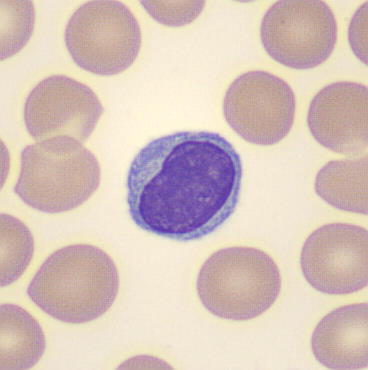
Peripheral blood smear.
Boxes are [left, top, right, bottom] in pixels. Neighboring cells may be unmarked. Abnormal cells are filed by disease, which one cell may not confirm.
Chronic lymphocytic leukemia cell: [123, 124, 245, 242]